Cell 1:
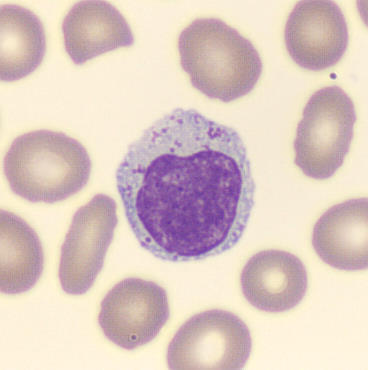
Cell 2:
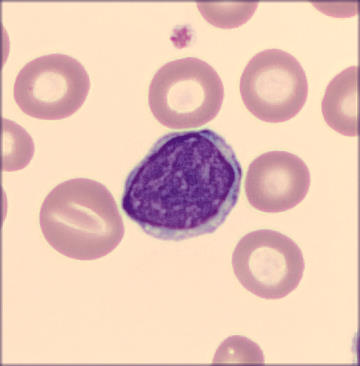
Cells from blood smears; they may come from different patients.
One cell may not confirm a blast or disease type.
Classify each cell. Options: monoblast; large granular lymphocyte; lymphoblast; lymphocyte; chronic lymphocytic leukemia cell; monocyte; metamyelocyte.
Cell 1: large granular lymphocyte
Cell 2: chronic lymphocytic leukemia cell